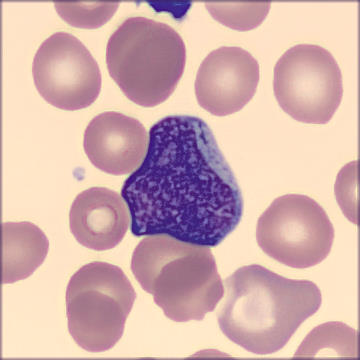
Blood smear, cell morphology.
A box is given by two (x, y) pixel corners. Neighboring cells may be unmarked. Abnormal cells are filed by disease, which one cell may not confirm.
Lymphoblast: (121, 113)-(245, 250)